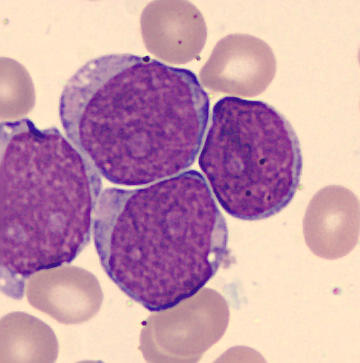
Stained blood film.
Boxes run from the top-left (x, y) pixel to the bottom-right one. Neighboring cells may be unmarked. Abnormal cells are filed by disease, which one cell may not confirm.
4 cells are marked: myeloblast (4).
(0, 118) to (98, 291): myeloblast
(57, 52) to (210, 182): myeloblast
(93, 170) to (229, 311): myeloblast
(199, 96) to (304, 220): myeloblast